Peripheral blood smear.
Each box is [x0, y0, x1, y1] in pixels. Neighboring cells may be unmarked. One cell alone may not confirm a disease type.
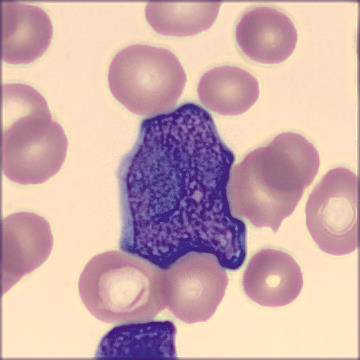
Lymphoblast: [116, 100, 247, 273]